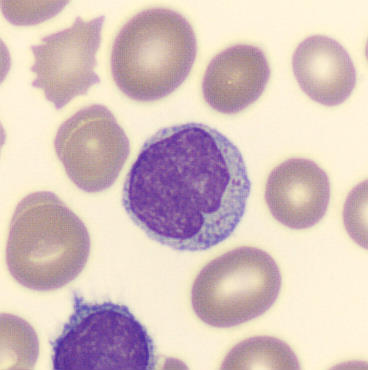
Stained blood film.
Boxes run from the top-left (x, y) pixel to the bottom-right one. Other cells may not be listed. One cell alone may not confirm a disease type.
Large granular lymphocyte: (121, 119) to (255, 256)